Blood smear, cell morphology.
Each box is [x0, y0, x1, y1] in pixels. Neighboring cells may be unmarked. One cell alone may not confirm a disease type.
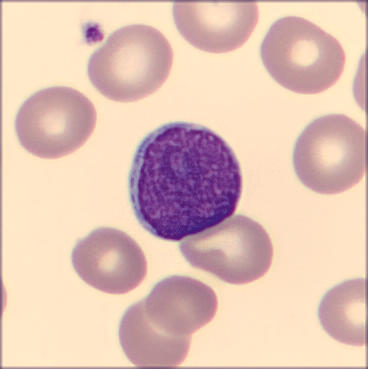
Lymphoblast: [127, 119, 242, 241]